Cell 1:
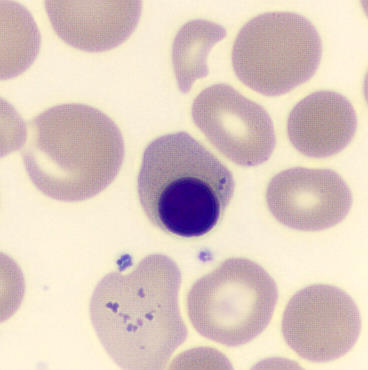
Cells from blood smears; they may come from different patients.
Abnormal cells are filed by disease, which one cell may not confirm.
Erythroblast.
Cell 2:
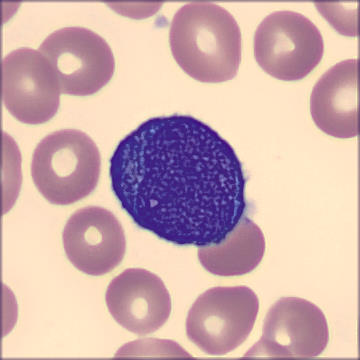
Acute promyelocytic leukemia (AML-M3) cell.